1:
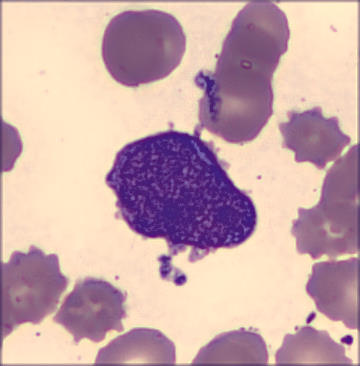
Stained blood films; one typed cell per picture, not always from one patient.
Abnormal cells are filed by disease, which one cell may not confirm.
Acute promyelocytic leukemia (AML-M3) cell.
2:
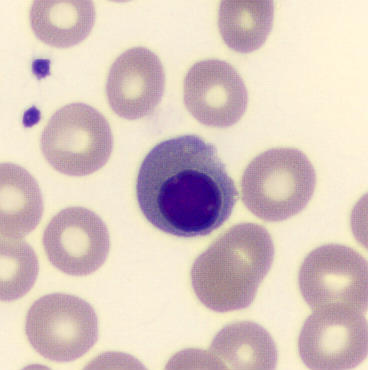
Erythroblast.
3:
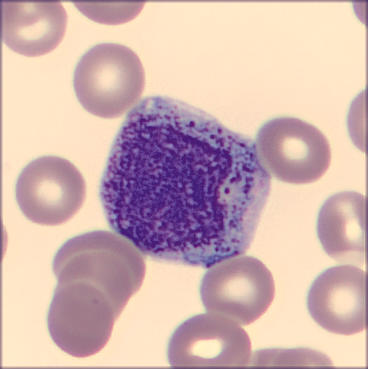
Myelocyte.